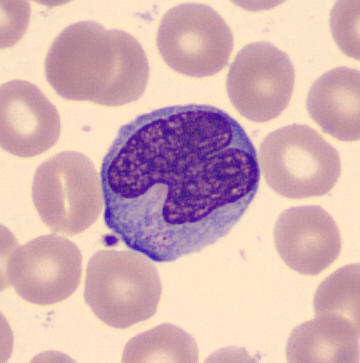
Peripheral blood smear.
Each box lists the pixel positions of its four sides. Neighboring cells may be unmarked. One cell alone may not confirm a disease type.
Hyperbasophilic/activated lymphocyte: left=98, top=102, right=261, bottom=263